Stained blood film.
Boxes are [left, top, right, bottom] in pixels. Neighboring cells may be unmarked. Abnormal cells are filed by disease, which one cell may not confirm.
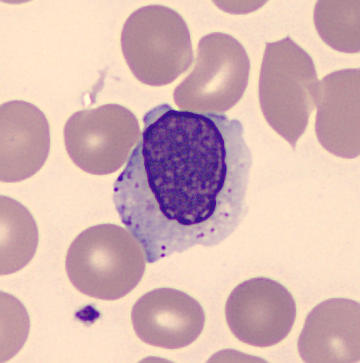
Large granular lymphocyte: [112, 104, 251, 260]